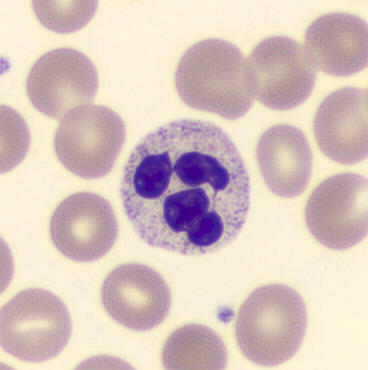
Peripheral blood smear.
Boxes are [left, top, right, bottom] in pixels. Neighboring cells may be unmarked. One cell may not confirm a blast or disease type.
Neutrophil: [120, 117, 254, 259]